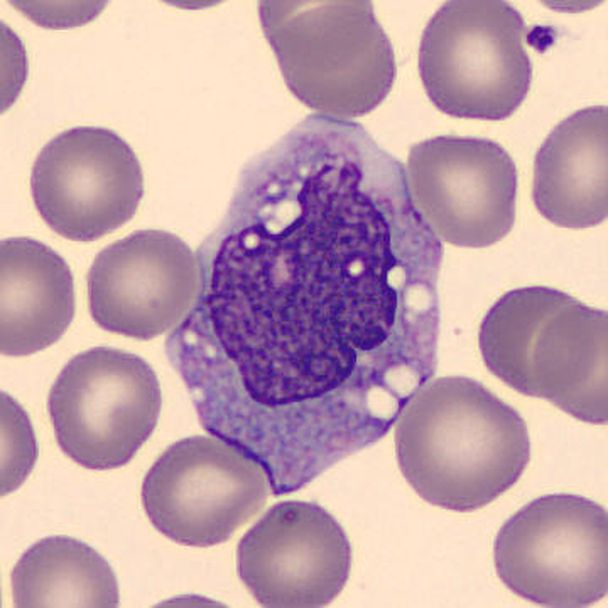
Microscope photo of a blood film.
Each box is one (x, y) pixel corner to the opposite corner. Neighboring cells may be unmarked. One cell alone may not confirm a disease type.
Monocyte: (164, 105) to (447, 494)